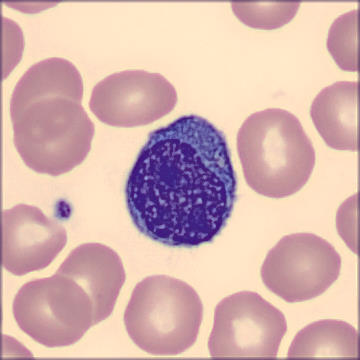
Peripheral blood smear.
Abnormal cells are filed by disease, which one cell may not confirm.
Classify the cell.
This is a mantle cell lymphoma cell.